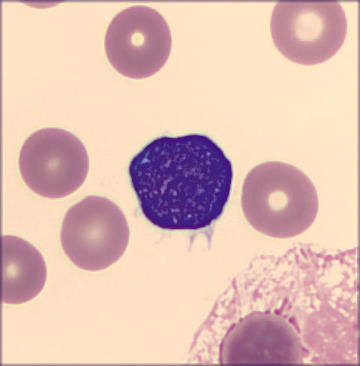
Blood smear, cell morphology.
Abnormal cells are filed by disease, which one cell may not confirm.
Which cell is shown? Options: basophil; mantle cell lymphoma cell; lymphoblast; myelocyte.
Lymphoblast.